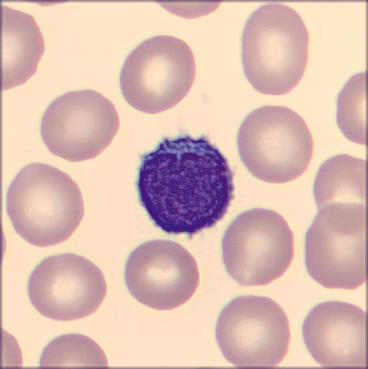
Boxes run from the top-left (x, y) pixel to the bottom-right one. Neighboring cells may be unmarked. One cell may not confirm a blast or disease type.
Blood smear, cell morphology.
Lymphocyte: (133, 132) to (234, 236)